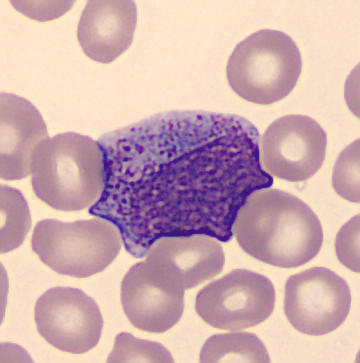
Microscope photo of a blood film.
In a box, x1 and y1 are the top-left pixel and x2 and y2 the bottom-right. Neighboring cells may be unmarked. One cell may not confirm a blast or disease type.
Promyelocyte: x1=87 y1=103 x2=268 y2=259